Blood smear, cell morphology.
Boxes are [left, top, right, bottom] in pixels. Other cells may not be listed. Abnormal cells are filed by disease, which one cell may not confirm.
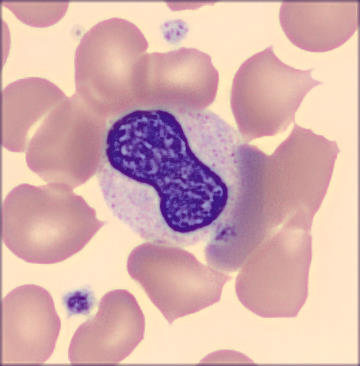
[97, 103, 264, 265]: metamyelocyte